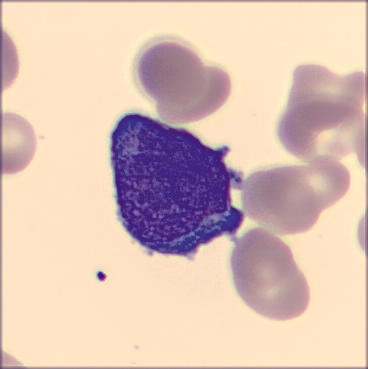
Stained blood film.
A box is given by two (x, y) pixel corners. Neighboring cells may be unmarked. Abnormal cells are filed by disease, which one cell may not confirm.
(105, 110)-(242, 260): acute promyelocytic leukemia (AML-M3) cell